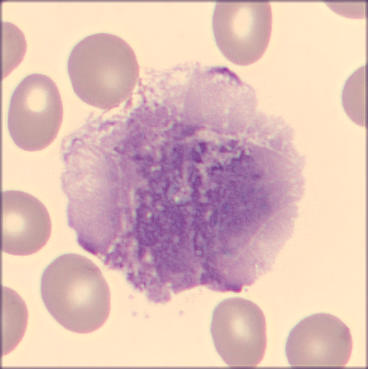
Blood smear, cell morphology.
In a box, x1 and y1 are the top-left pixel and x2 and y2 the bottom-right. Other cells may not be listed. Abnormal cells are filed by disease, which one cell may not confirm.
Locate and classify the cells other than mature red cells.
Lysed cell: x1=67 y1=64 x2=303 y2=302